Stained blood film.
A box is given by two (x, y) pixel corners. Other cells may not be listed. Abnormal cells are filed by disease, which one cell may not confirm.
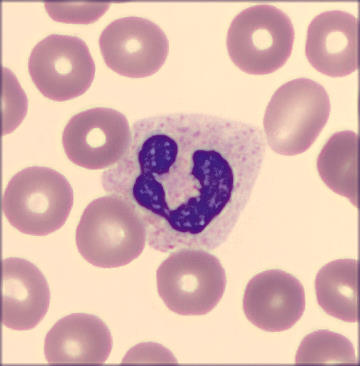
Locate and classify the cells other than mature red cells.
Neutrophil: (102, 109)-(264, 253)